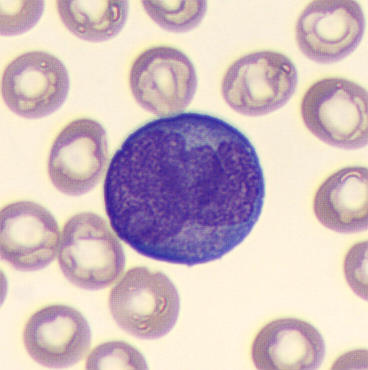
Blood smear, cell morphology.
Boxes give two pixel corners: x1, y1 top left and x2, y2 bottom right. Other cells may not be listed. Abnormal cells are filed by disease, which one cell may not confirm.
x1=98 y1=106 x2=273 y2=270: acute promyelocytic leukemia (AML-M3) cell